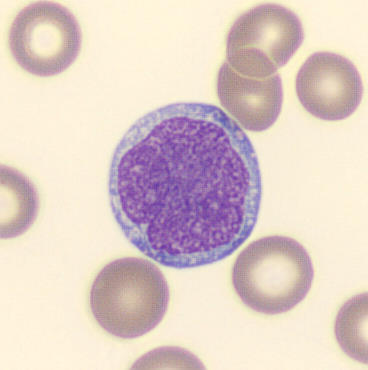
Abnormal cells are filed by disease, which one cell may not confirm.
Microscope photo of a blood film.
Classified as a monoblast.